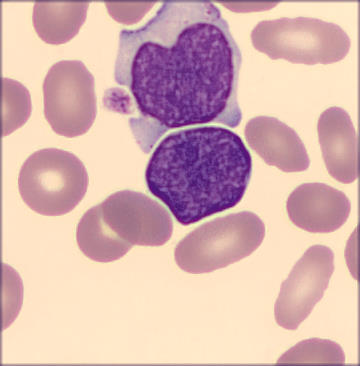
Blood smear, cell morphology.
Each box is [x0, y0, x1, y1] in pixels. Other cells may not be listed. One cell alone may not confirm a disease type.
[80, 13, 262, 124]: hyperbasophilic/activated lymphocyte
[144, 124, 252, 224]: lymphoblast